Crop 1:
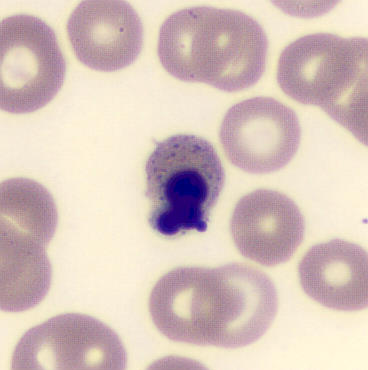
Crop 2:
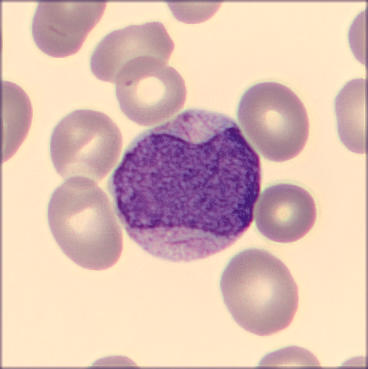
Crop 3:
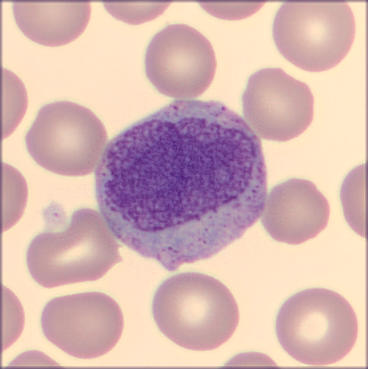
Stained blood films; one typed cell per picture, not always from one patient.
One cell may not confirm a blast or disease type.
Crop 1: erythroblast
Crop 2: acute promyelocytic leukemia (AML-M3) cell
Crop 3: monocyte